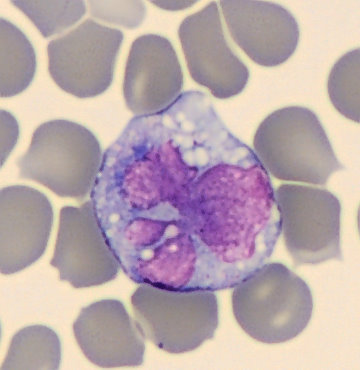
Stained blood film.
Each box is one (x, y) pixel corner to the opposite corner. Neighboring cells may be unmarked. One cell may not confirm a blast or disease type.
(89, 87) to (281, 298): monocyte